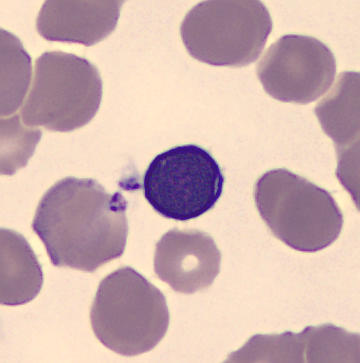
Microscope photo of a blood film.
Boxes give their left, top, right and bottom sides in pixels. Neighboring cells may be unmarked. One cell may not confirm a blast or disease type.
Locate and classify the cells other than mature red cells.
Lymphocyte: left=140, top=141, right=225, bottom=221